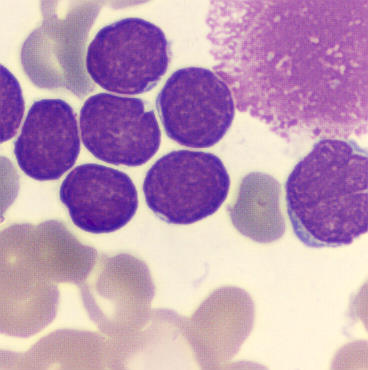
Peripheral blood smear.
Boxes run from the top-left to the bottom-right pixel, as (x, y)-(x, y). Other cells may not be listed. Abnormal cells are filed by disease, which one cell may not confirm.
(13, 82)-(95, 186): follicular lymphoma cell
(58, 149)-(128, 246): follicular lymphoma cell
(84, 12)-(171, 95): follicular lymphoma cell
(141, 148)-(232, 225): follicular lymphoma cell
(150, 55)-(223, 147): follicular lymphoma cell
(281, 135)-(368, 249): follicular lymphoma cell
6 cells are marked: follicular lymphoma cell (6).